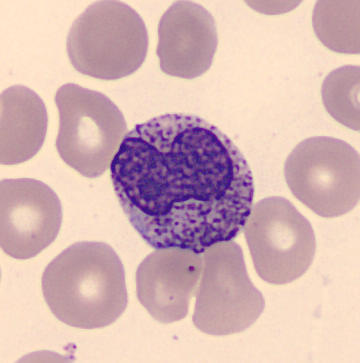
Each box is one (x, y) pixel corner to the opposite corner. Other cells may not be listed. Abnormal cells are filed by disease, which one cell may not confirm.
Blood smear, cell morphology.
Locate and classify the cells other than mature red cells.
Metamyelocyte: (108, 111) to (255, 254)